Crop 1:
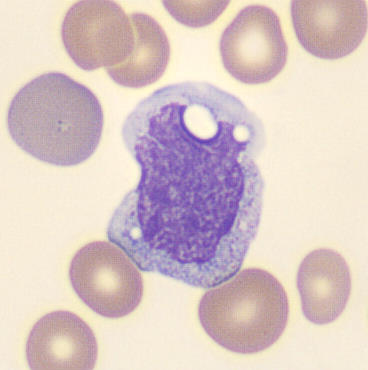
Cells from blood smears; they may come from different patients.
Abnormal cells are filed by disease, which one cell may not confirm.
Monocyte.
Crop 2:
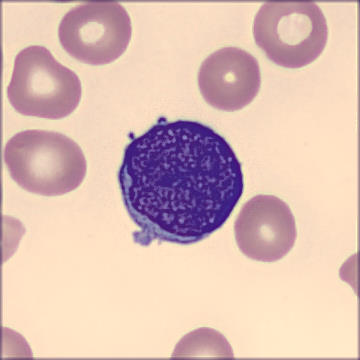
Undifferentiated blast.